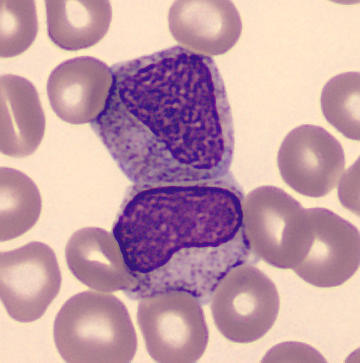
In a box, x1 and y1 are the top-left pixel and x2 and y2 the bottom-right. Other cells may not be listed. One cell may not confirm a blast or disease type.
Peripheral blood smear.
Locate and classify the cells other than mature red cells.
Metamyelocyte: x1=89 y1=45 x2=236 y2=187
Metamyelocyte: x1=110 y1=170 x2=253 y2=306